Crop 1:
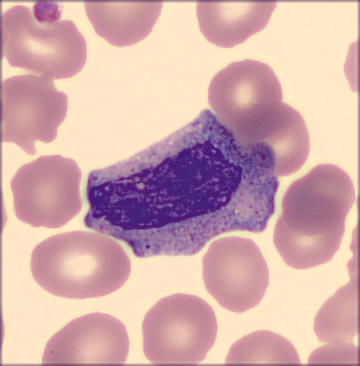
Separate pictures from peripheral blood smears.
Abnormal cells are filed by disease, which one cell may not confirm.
Myelocyte.
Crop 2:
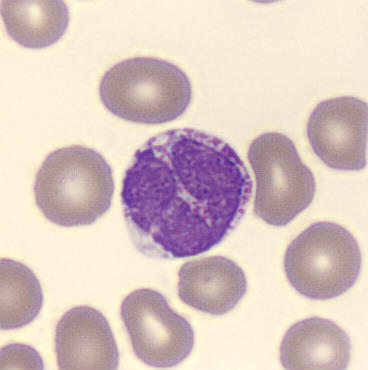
Basophil.
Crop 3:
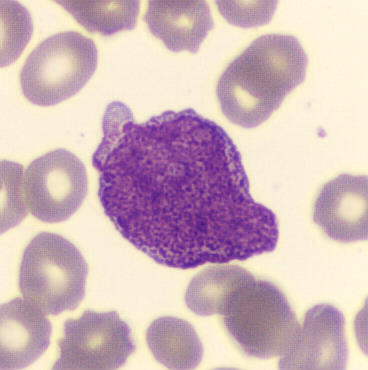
Acute promyelocytic leukemia (AML-M3) cell.